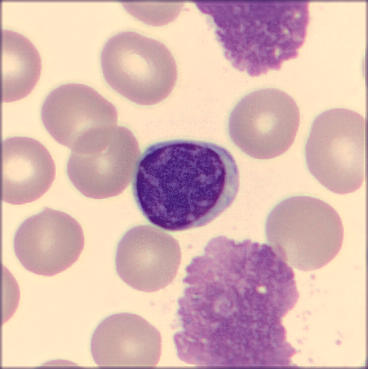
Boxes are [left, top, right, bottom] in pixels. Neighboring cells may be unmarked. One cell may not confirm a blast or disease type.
Stained blood film.
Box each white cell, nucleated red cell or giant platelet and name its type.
Chronic lymphocytic leukemia cell: [131, 135, 241, 231]
Lysed cell: [163, 242, 296, 365]